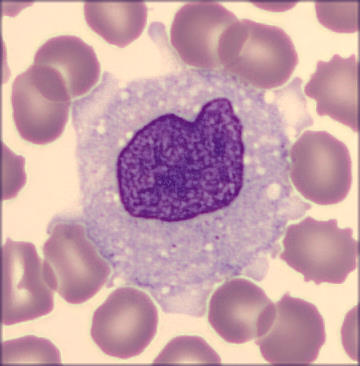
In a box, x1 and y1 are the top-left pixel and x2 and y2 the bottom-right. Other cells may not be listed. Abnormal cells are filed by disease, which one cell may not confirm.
Stained blood film.
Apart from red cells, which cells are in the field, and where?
Monocyte: x1=78 y1=64 x2=299 y2=306